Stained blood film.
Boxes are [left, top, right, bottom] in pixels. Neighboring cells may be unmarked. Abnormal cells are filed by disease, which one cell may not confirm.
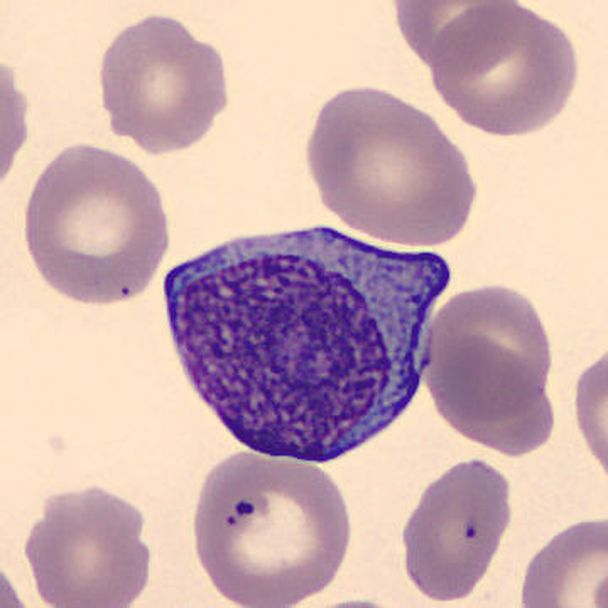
[160, 222, 449, 465]: myeloblast